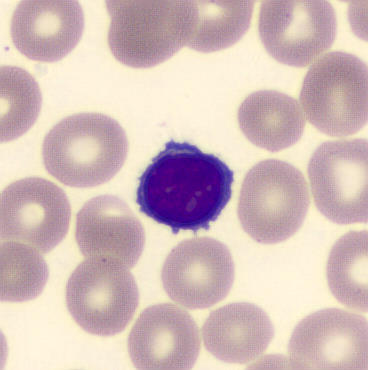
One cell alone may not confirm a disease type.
Blood smear, cell morphology.
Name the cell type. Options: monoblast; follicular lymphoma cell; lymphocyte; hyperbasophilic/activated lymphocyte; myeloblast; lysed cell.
Lymphocyte.